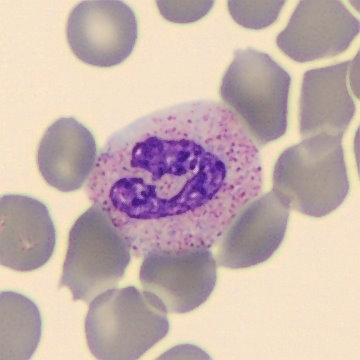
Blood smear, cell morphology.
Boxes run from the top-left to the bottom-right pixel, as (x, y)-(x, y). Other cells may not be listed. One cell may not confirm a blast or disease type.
Neutrophil: (88, 98)-(261, 261)